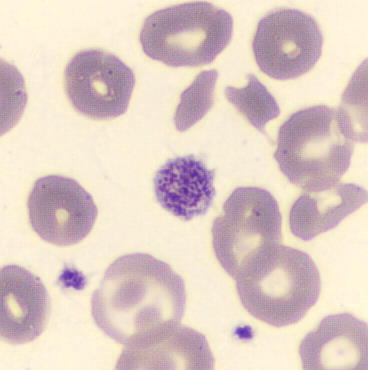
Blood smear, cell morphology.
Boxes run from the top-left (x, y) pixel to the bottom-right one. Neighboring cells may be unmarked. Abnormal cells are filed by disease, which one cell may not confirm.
(139, 133) to (221, 222): giant platelet